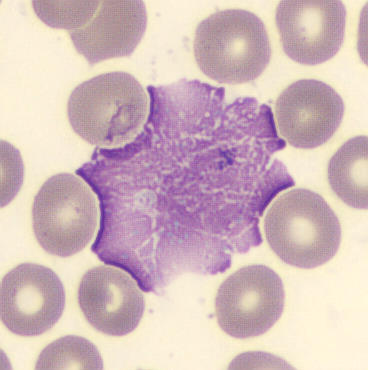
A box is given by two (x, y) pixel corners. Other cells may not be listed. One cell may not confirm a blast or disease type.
Peripheral blood smear.
Lysed cell: (76, 74)-(297, 297)